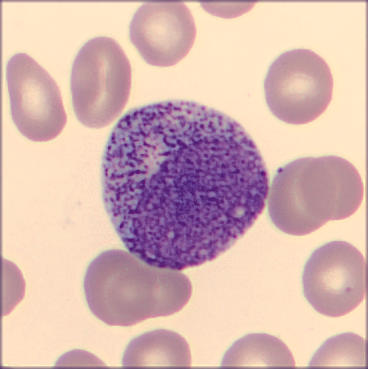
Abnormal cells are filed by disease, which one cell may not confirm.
Blood smear, cell morphology.
Cell type: promyelocyte.